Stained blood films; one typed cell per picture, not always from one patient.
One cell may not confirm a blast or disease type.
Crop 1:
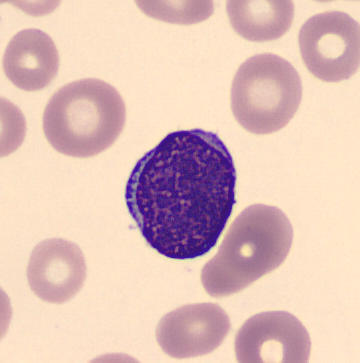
Lymphoblast.
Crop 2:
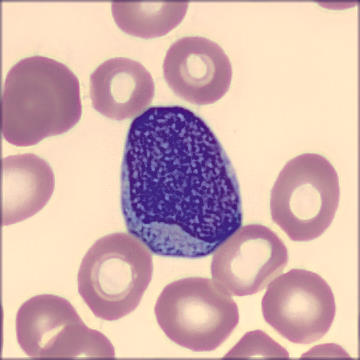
Myeloblast.
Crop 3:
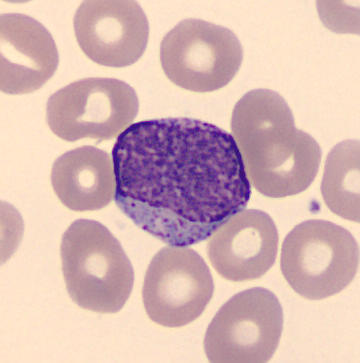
Myelocyte.
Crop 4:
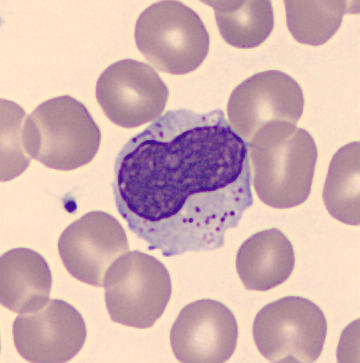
Large granular lymphocyte.